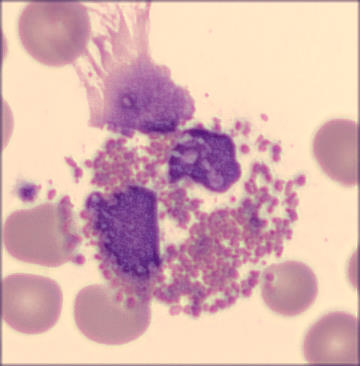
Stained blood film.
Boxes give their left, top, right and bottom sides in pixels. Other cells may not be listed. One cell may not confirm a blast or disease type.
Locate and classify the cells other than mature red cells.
Lysed cell: left=82, top=67, right=295, bottom=323